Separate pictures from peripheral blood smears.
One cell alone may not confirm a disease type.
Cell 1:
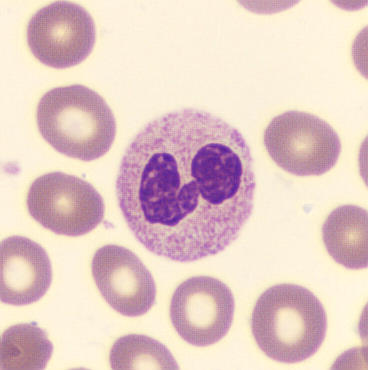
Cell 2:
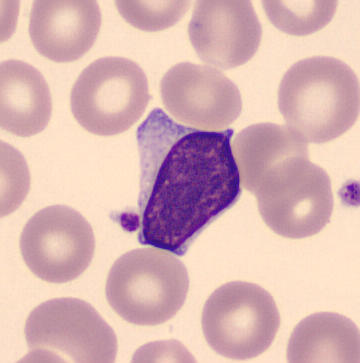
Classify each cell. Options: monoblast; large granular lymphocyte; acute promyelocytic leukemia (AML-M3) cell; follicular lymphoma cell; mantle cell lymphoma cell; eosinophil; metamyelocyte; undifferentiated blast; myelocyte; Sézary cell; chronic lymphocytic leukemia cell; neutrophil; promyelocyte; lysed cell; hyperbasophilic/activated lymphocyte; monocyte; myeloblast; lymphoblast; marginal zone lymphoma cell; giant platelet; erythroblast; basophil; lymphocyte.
Cell 1: neutrophil
Cell 2: chronic lymphocytic leukemia cell